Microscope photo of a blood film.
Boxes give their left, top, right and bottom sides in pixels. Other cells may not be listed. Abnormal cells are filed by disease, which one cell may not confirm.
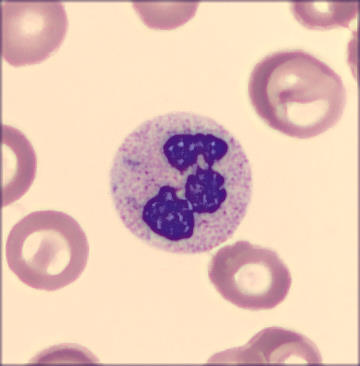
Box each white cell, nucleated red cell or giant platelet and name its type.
Neutrophil: left=108, top=108, right=253, bottom=255